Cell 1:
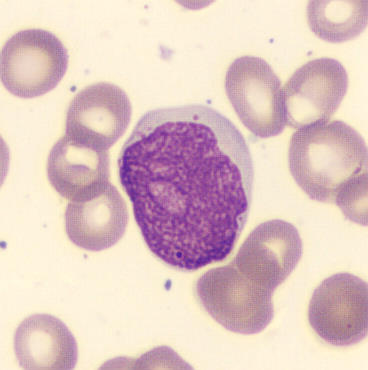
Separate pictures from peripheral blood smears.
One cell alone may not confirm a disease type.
Lymphoblast.
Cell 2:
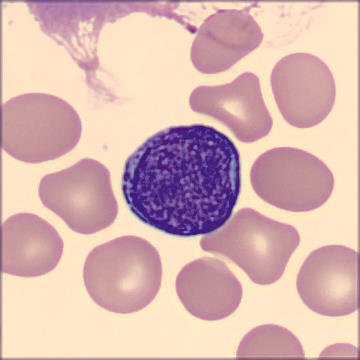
Undifferentiated blast.
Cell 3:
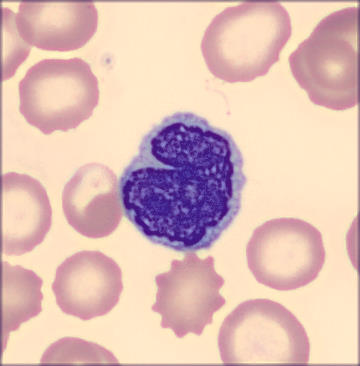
Follicular lymphoma cell.
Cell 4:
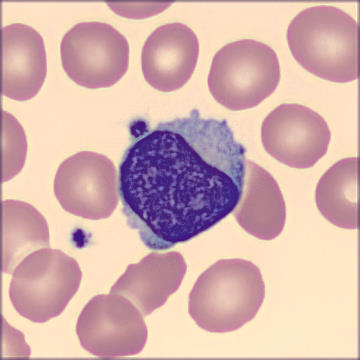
Chronic lymphocytic leukemia cell.
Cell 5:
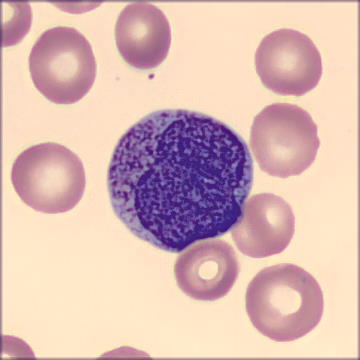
Acute promyelocytic leukemia (AML-M3) cell.
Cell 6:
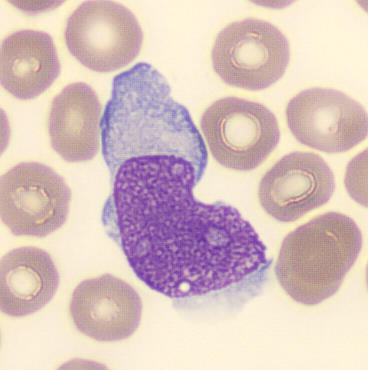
Myeloblast.